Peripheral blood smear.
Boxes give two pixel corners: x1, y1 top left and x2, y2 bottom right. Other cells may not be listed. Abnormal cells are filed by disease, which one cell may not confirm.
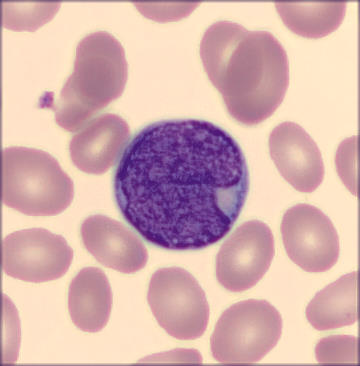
x1=111 y1=116 x2=252 y2=253: lymphoblast